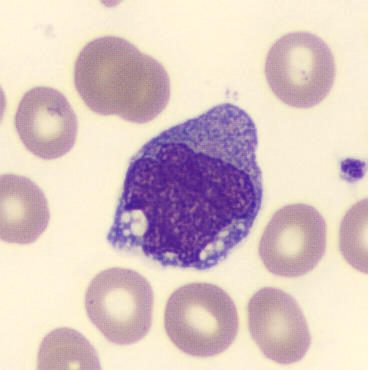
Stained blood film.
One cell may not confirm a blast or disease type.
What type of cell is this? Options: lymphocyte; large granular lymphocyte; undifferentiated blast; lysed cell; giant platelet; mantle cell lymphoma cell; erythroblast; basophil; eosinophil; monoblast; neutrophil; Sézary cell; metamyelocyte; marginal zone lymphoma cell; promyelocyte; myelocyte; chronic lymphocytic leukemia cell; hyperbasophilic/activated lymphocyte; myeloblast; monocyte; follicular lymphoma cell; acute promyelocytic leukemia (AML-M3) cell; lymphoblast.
Monocyte.